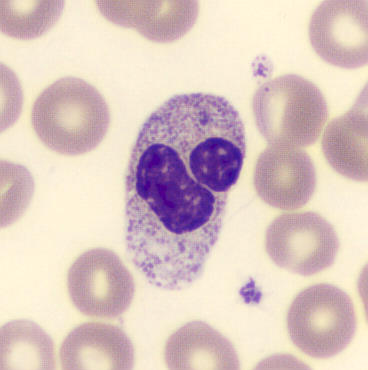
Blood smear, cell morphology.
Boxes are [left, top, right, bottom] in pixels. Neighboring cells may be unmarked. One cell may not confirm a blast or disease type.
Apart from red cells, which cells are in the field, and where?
Neutrophil: [122, 86, 247, 295]